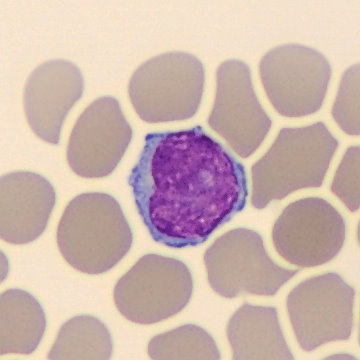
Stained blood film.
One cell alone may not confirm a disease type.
Classified as a lymphocyte.